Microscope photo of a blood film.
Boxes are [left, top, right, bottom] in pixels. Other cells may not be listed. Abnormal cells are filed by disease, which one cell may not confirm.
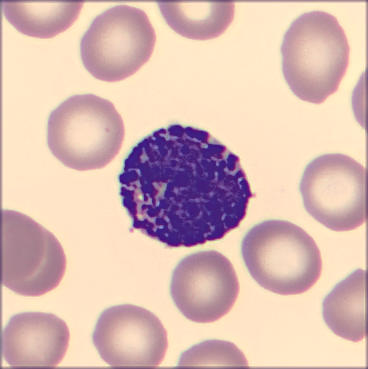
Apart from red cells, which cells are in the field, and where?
Basophil: [116, 121, 253, 250]